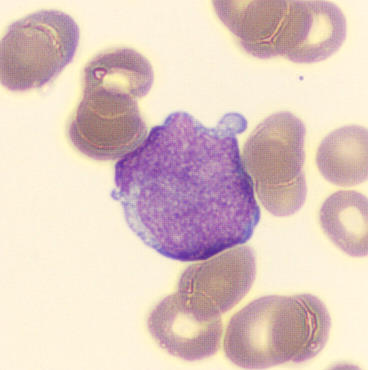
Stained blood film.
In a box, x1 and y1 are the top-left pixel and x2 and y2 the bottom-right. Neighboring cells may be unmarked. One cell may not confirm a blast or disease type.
x1=109 y1=110 x2=263 y2=267: acute promyelocytic leukemia (AML-M3) cell